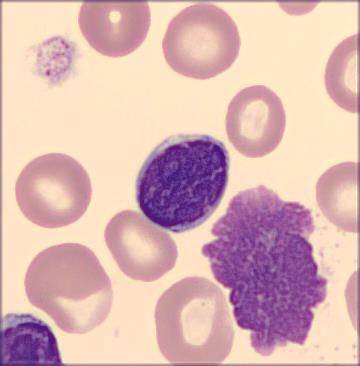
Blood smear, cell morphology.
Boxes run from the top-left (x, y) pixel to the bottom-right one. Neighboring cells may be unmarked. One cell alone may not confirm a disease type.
Chronic lymphocytic leukemia cell: (133, 131) to (230, 232)
Lysed cell: (203, 206) to (321, 346)